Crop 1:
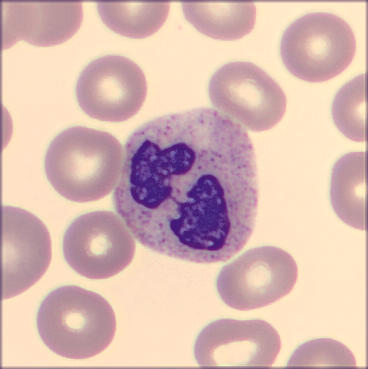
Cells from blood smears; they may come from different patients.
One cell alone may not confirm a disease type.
Neutrophil.
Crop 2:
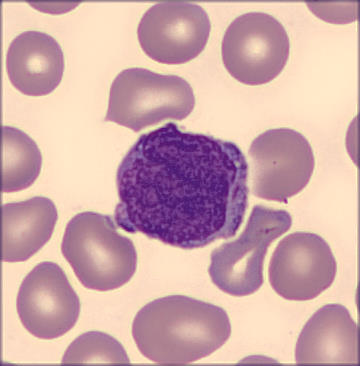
Acute promyelocytic leukemia (AML-M3) cell.
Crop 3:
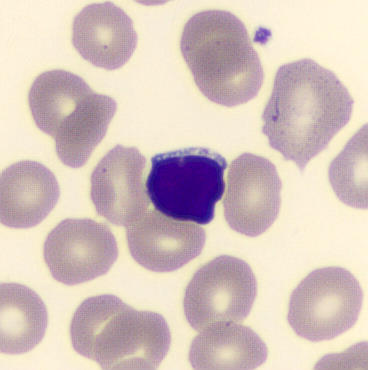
Chronic lymphocytic leukemia cell.